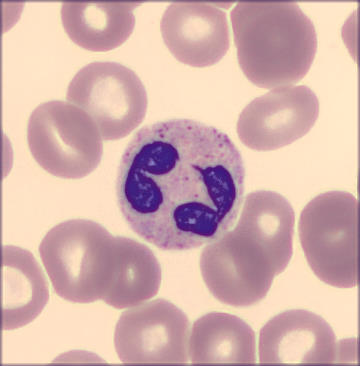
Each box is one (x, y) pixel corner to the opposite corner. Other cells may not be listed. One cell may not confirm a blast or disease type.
Peripheral blood smear.
(114, 117) to (246, 253): neutrophil